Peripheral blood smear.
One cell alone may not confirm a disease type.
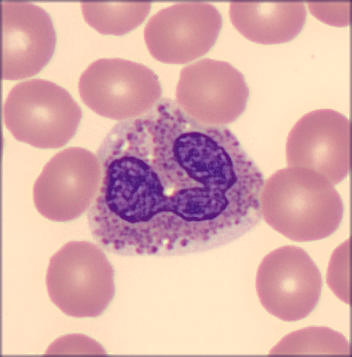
Cell type: eosinophil.